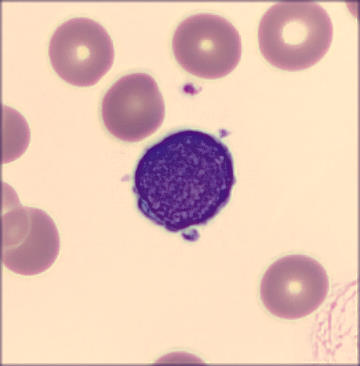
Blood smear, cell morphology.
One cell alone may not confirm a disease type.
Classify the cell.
Lymphoblast.